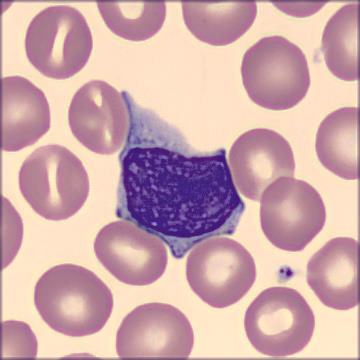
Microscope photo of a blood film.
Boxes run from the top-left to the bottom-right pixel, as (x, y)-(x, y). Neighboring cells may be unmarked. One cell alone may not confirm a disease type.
Chronic lymphocytic leukemia cell: (114, 104)-(244, 260)